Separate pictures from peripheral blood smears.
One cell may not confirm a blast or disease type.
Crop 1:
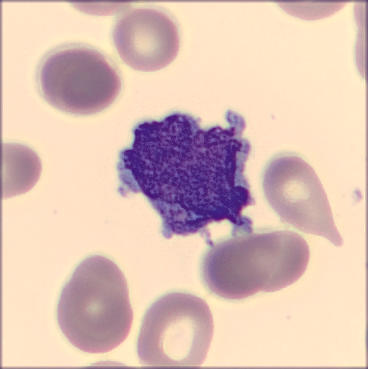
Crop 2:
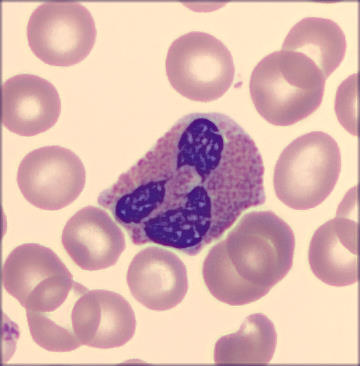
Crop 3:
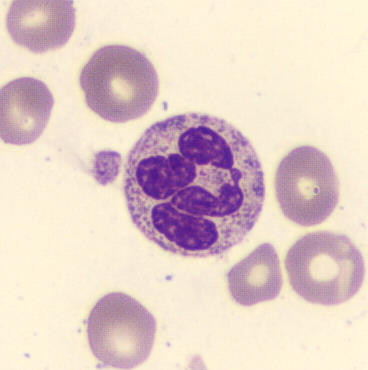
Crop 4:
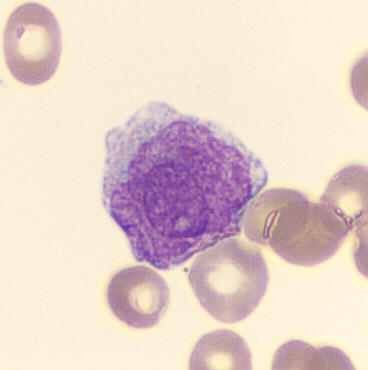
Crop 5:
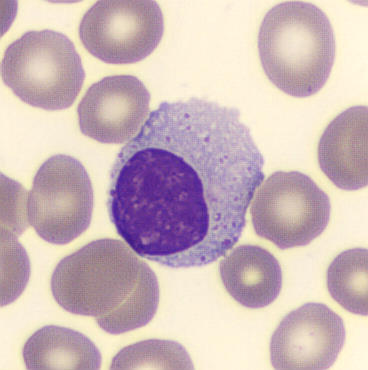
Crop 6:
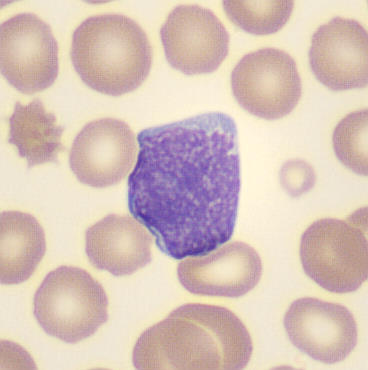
Crop 1: acute promyelocytic leukemia (AML-M3) cell
Crop 2: eosinophil
Crop 3: neutrophil
Crop 4: acute promyelocytic leukemia (AML-M3) cell
Crop 5: large granular lymphocyte
Crop 6: undifferentiated blast